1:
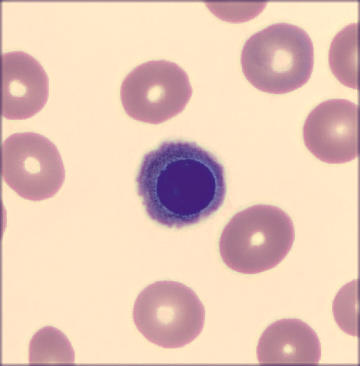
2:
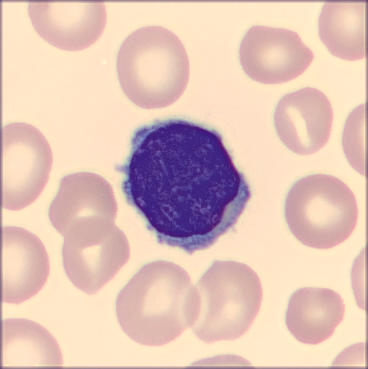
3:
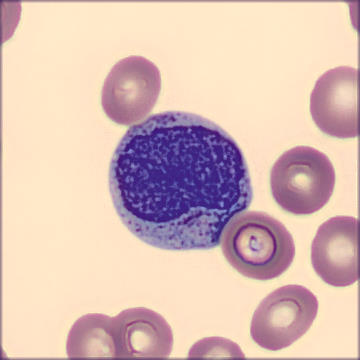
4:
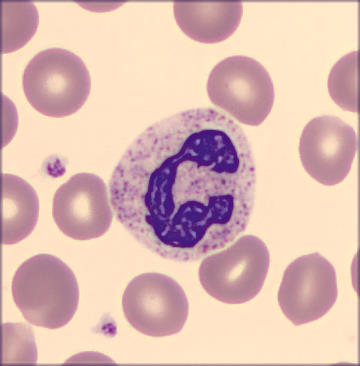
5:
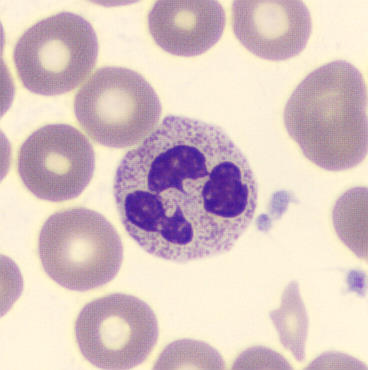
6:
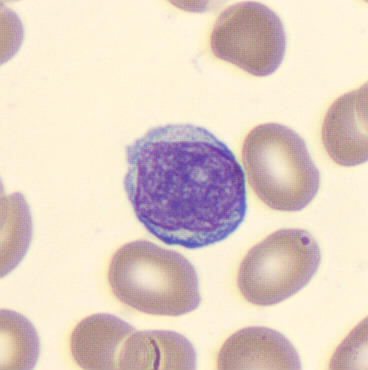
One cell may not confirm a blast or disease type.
Separate pictures from peripheral blood smears.
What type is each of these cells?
1: erythroblast
2: Sézary cell
3: acute promyelocytic leukemia (AML-M3) cell
4: neutrophil
5: neutrophil
6: chronic lymphocytic leukemia cell